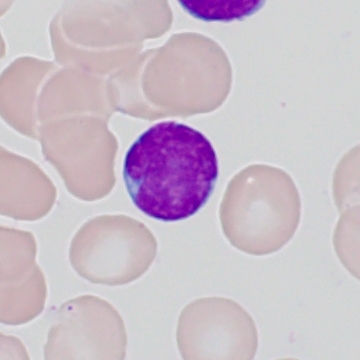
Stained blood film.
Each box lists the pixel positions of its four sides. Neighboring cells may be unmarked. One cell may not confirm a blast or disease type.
left=118, top=116, right=221, bottom=226: follicular lymphoma cell